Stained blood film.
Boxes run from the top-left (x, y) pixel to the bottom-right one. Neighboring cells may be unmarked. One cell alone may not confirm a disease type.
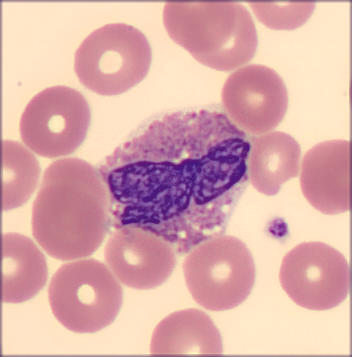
Eosinophil: (101, 106) to (253, 256)